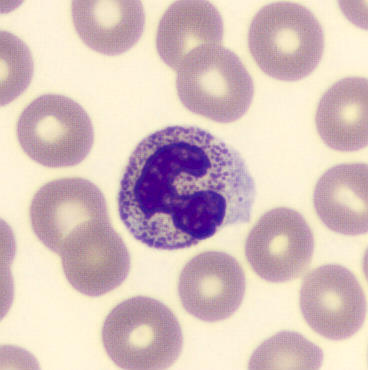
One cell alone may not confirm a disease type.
Blood smear, cell morphology.
Classified as a neutrophil.